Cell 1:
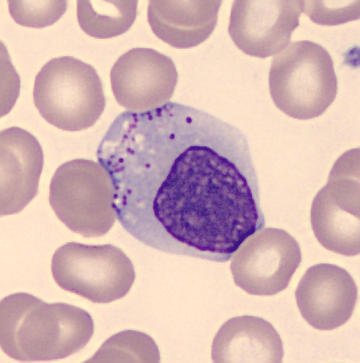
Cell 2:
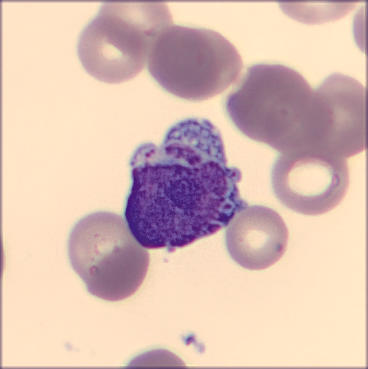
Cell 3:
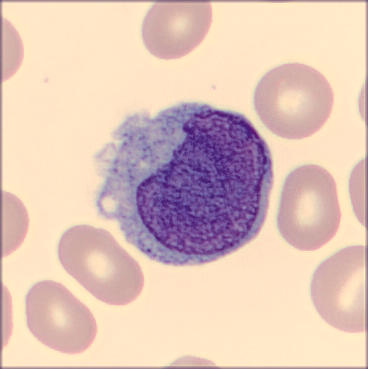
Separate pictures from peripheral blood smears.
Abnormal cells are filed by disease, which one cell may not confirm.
Cell 1: large granular lymphocyte
Cell 2: myeloblast
Cell 3: monoblast